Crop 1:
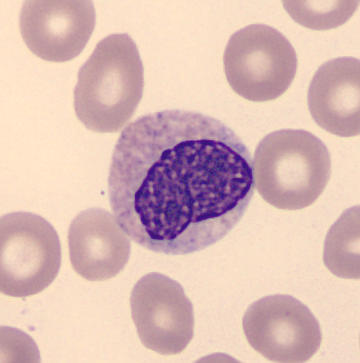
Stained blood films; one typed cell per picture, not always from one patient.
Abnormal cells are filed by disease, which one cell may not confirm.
Metamyelocyte.
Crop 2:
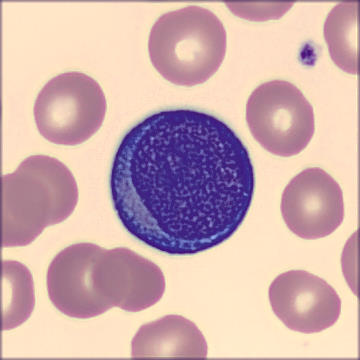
Myeloblast.
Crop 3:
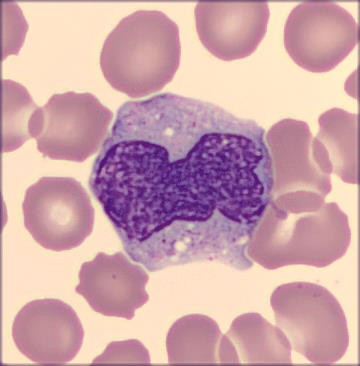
Monocyte.
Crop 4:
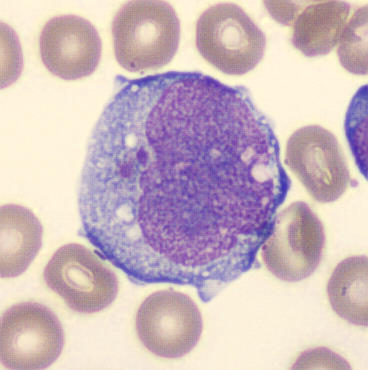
Monoblast.
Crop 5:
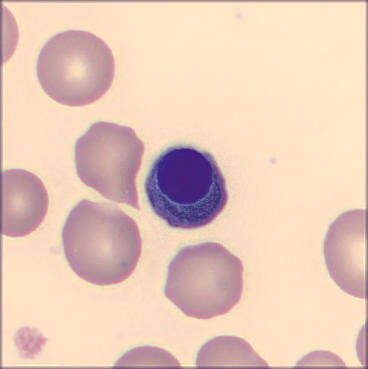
Erythroblast.
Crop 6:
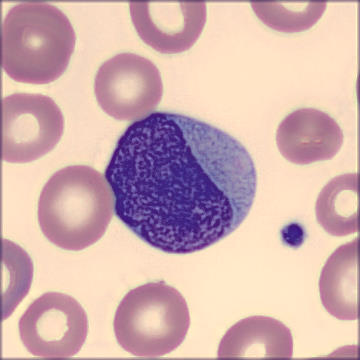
Myeloblast.
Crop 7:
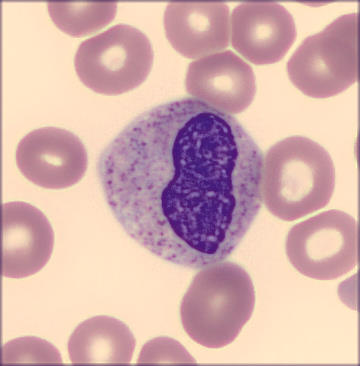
Metamyelocyte.
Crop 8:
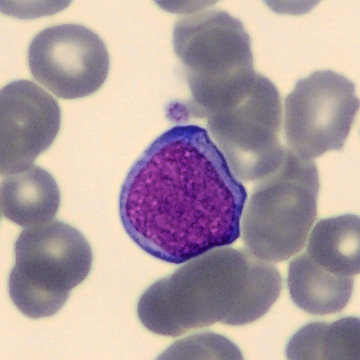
Undifferentiated blast.